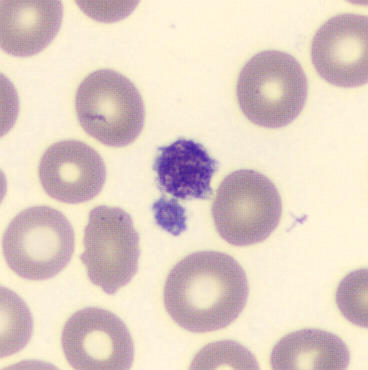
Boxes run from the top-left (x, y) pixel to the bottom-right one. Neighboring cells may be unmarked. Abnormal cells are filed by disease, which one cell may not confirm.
Blood smear, cell morphology.
Giant platelet: (150, 138) to (221, 201)